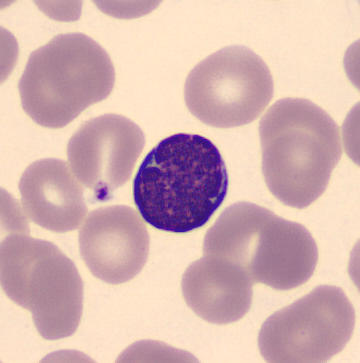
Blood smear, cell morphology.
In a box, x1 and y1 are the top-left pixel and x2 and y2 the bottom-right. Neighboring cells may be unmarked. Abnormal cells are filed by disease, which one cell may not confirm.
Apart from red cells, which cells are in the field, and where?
Chronic lymphocytic leukemia cell: x1=131 y1=131 x2=229 y2=234